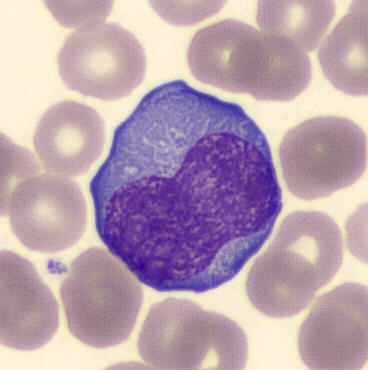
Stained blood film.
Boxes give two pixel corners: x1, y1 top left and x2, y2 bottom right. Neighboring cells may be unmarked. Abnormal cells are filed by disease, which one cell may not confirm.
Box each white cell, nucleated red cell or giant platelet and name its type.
Hyperbasophilic/activated lymphocyte: x1=89 y1=75 x2=282 y2=297